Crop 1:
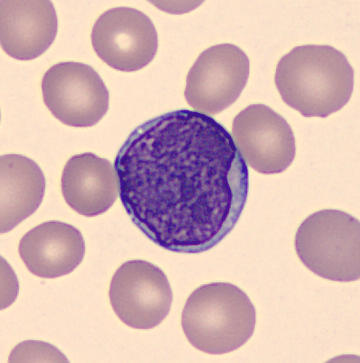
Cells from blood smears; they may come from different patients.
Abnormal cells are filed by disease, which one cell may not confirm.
Lymphoblast.
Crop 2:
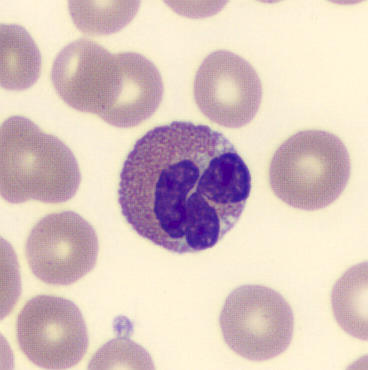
Eosinophil.